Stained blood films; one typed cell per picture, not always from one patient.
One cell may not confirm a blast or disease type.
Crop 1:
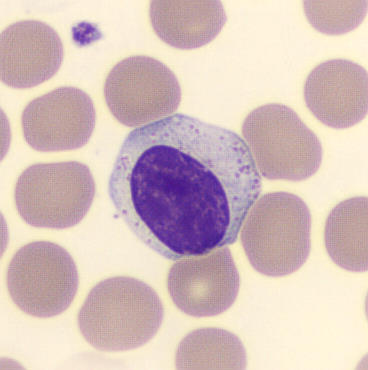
Large granular lymphocyte.
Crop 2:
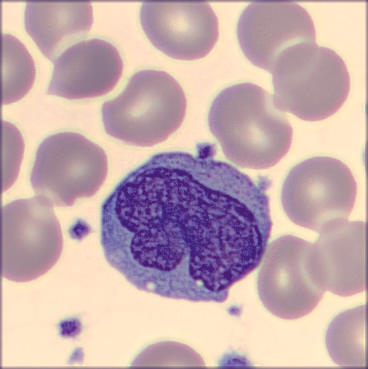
Monocyte.
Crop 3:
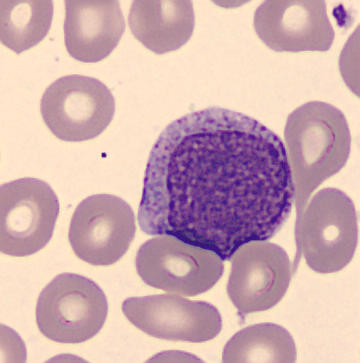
Myelocyte.